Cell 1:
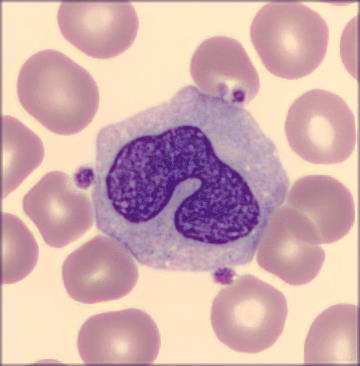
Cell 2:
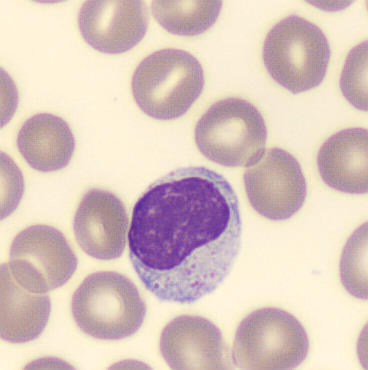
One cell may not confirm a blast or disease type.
Separate pictures from peripheral blood smears.
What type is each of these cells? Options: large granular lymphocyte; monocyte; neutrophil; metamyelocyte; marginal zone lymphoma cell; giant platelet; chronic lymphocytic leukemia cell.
Cell 1: monocyte
Cell 2: large granular lymphocyte